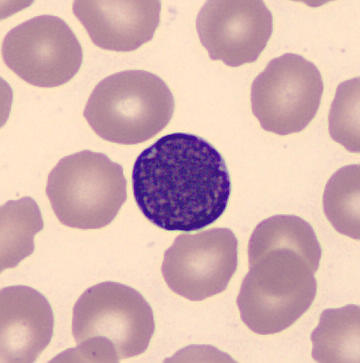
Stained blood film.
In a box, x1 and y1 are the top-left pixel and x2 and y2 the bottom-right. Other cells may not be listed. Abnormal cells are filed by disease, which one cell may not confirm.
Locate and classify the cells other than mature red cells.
Follicular lymphoma cell: x1=129 y1=131 x2=232 y2=233